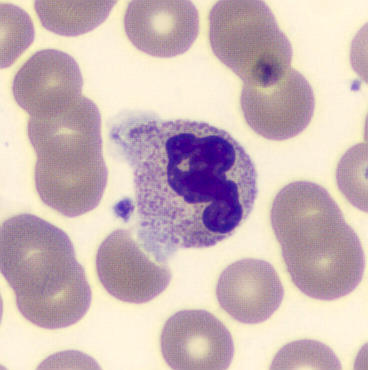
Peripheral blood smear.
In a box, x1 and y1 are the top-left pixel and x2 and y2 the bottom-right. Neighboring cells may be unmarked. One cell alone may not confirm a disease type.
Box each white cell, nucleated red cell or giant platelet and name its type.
Neutrophil: x1=125 y1=112 x2=259 y2=260